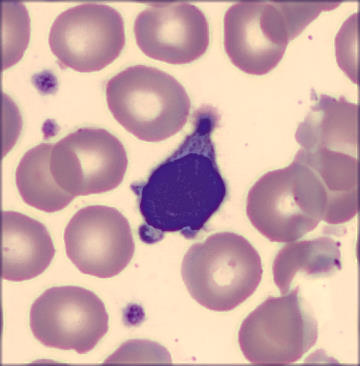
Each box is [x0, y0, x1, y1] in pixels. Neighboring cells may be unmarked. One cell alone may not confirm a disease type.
Blood smear, cell morphology.
Large granular lymphocyte: [130, 117, 227, 240]